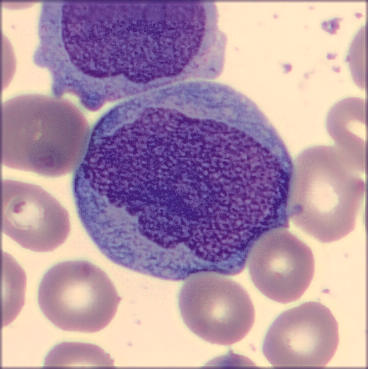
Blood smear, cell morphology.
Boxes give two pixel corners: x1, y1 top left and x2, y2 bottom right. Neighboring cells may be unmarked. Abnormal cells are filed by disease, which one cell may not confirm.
x1=73 y1=80 x2=292 y2=283: monoblast